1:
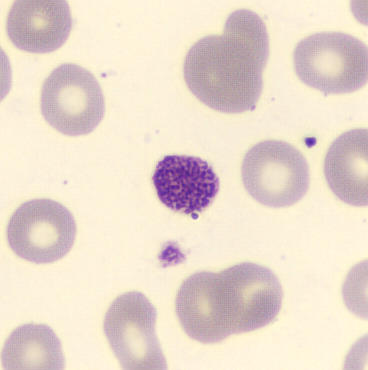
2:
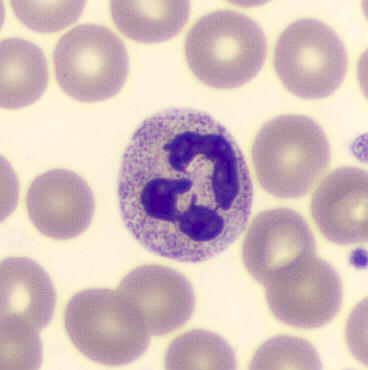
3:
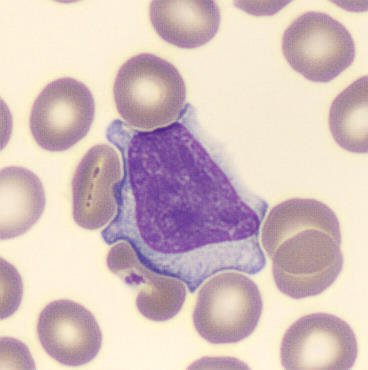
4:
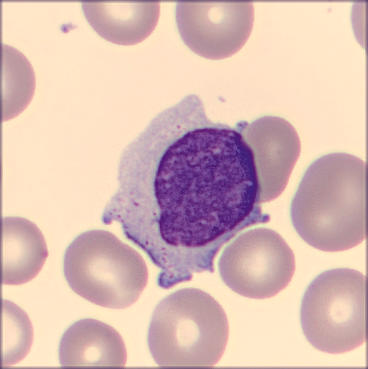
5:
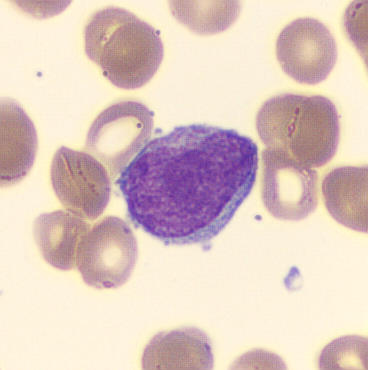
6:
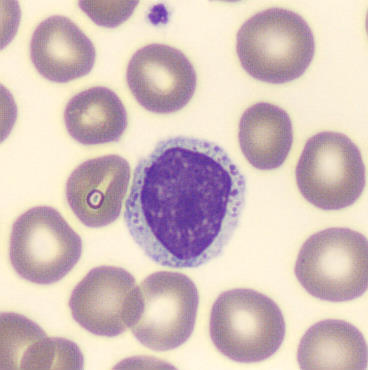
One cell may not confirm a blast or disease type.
Stained blood films; one typed cell per picture, not always from one patient.
1: giant platelet
2: neutrophil
3: hyperbasophilic/activated lymphocyte
4: large granular lymphocyte
5: acute promyelocytic leukemia (AML-M3) cell
6: large granular lymphocyte